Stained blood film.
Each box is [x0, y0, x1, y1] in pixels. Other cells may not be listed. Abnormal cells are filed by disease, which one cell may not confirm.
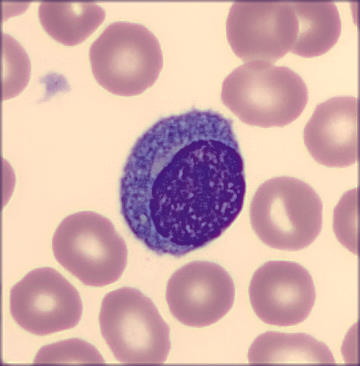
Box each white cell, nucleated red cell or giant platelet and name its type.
Hyperbasophilic/activated lymphocyte: [117, 107, 249, 258]